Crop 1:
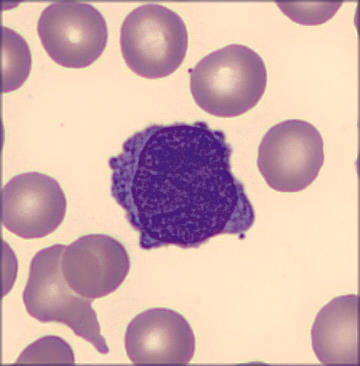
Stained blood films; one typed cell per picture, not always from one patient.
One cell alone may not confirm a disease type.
Acute promyelocytic leukemia (AML-M3) cell.
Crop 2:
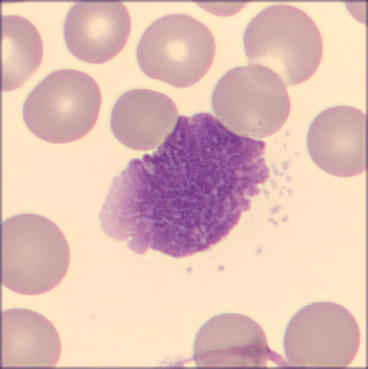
Lysed cell.